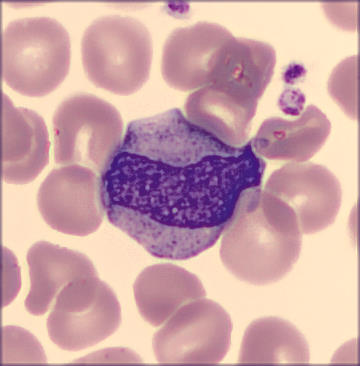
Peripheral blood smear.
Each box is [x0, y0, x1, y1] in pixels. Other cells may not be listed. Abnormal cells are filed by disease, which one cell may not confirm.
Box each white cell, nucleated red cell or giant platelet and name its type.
Metamyelocyte: [97, 109, 263, 261]